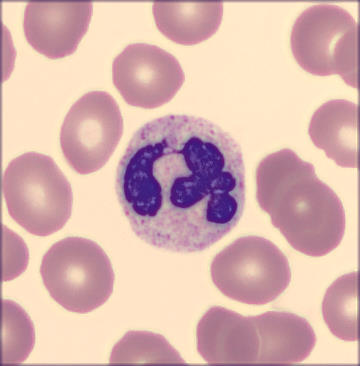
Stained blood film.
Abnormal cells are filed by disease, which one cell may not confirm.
Cell type: neutrophil.